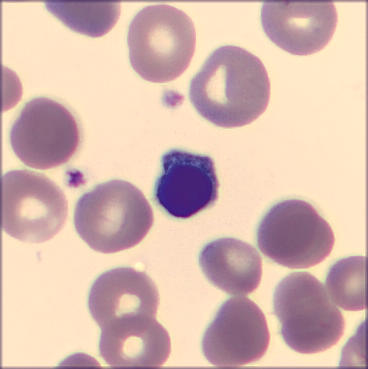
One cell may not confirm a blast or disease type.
Stained blood film.
Erythroblast.